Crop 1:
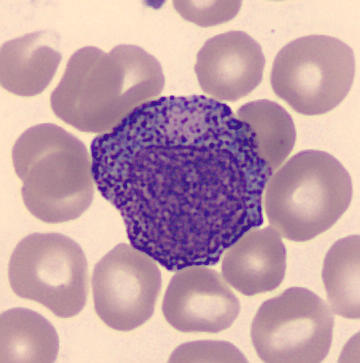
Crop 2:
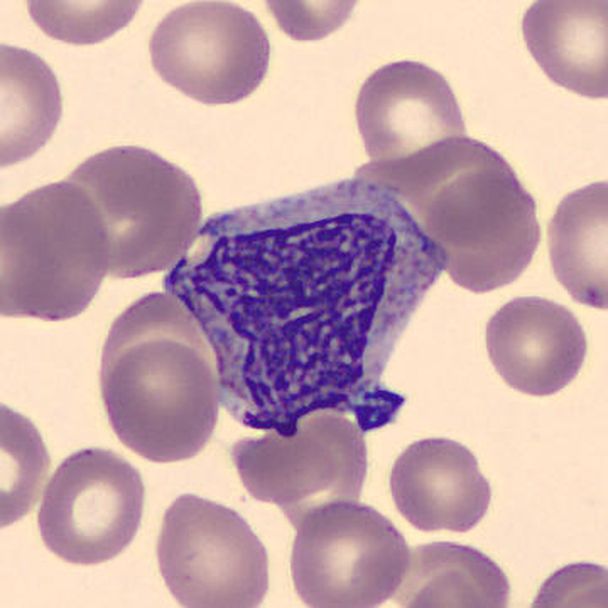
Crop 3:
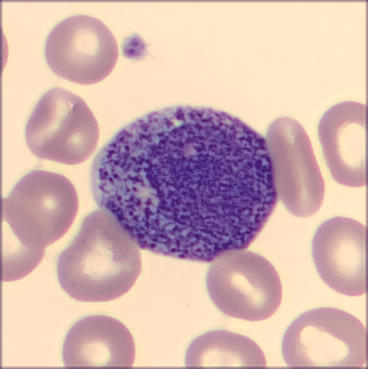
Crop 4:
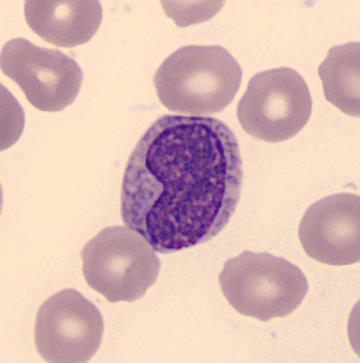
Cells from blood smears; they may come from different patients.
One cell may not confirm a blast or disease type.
Crop 1: promyelocyte
Crop 2: myelocyte
Crop 3: promyelocyte
Crop 4: metamyelocyte